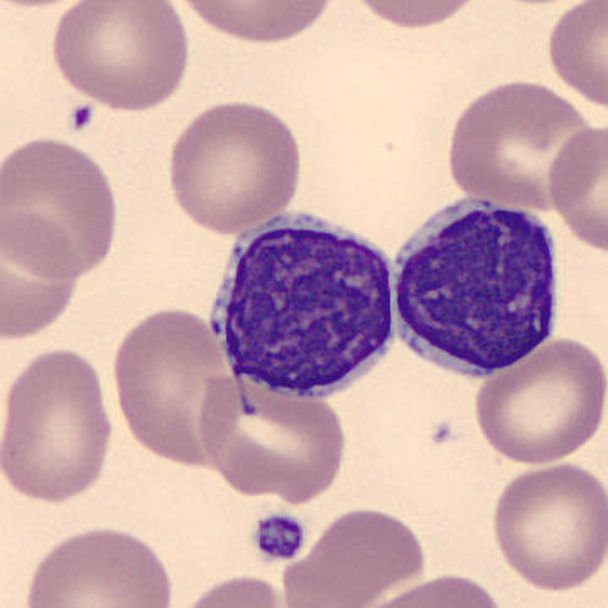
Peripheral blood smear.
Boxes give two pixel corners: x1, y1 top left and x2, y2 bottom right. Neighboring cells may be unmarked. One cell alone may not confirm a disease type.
x1=212 y1=208 x2=394 y2=407: chronic lymphocytic leukemia cell
x1=391 y1=194 x2=558 y2=376: chronic lymphocytic leukemia cell